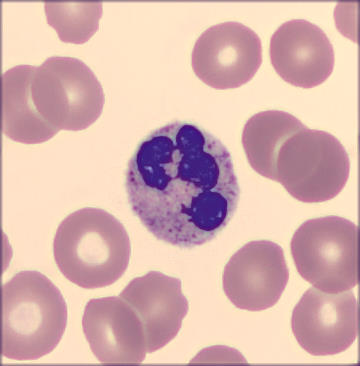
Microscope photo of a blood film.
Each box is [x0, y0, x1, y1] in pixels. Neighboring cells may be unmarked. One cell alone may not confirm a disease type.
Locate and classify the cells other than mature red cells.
Neutrophil: [124, 119, 239, 248]